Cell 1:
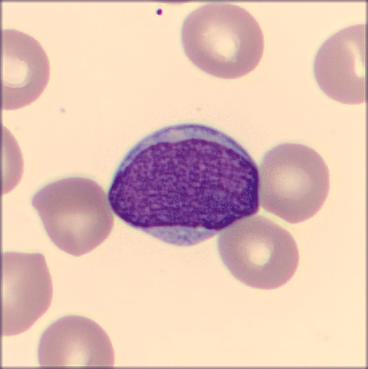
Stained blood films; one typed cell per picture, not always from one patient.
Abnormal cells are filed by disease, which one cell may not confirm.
Lymphoblast.
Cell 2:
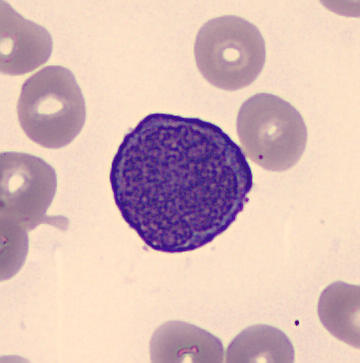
Acute promyelocytic leukemia (AML-M3) cell.
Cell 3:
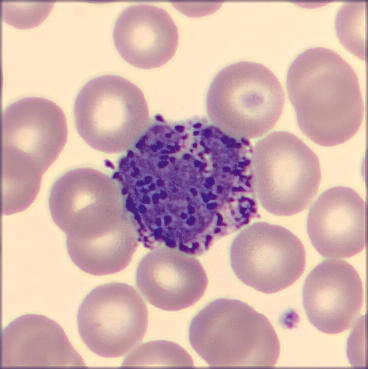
Basophil.
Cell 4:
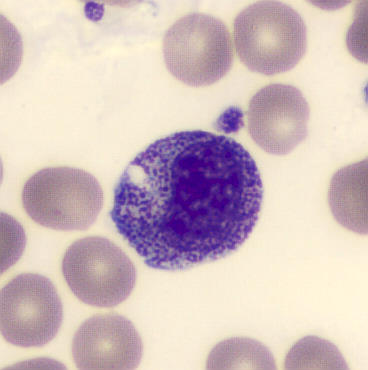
Promyelocyte.